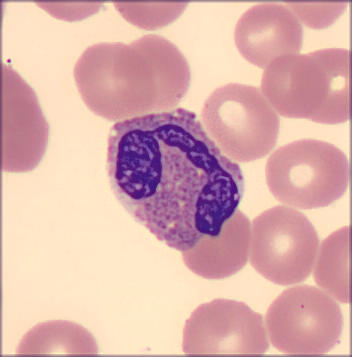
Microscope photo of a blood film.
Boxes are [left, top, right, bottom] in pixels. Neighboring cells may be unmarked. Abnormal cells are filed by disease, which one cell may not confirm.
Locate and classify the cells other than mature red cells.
Eosinophil: [105, 106, 246, 261]